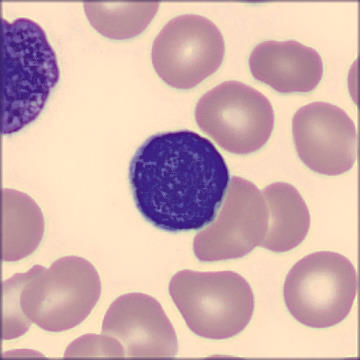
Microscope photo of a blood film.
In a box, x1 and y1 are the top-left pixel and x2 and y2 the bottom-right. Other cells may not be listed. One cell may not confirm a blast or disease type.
Sézary cell: x1=128 y1=129 x2=229 y2=233